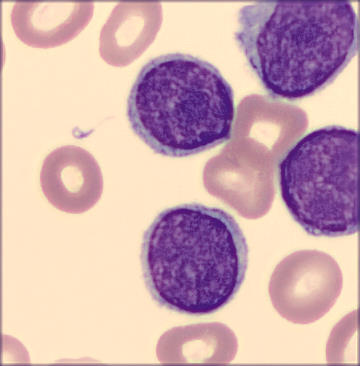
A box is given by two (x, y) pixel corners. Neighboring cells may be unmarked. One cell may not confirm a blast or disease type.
Peripheral blood smear.
4 cells are marked: chronic lymphocytic leukemia cell (4).
(124, 51)-(236, 159): chronic lymphocytic leukemia cell
(139, 201)-(249, 317): chronic lymphocytic leukemia cell
(234, 0)-(355, 100): chronic lymphocytic leukemia cell
(275, 124)-(359, 237): chronic lymphocytic leukemia cell